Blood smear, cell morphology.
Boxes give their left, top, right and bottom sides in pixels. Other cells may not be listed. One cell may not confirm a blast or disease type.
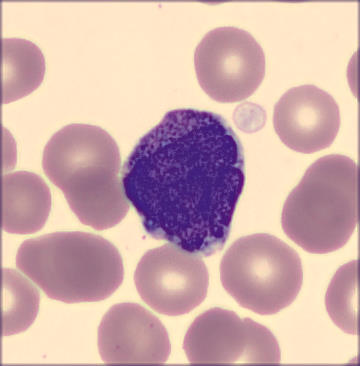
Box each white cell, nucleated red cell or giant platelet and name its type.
Acute promyelocytic leukemia (AML-M3) cell: left=120, top=105, right=248, bottom=256